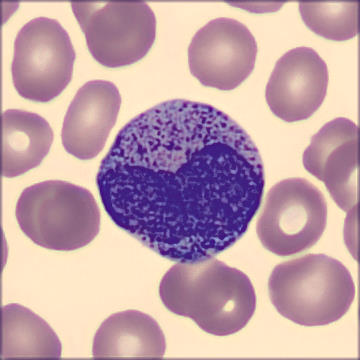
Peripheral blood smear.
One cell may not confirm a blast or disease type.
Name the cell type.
This is an acute promyelocytic leukemia (AML-M3) cell.